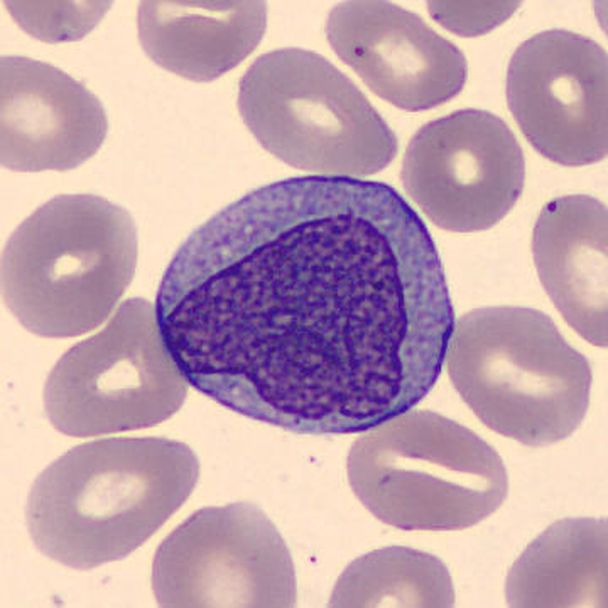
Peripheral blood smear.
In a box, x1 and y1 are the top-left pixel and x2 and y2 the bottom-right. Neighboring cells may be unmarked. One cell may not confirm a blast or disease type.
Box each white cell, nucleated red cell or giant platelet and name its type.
Myeloblast: x1=151 y1=172 x2=458 y2=440